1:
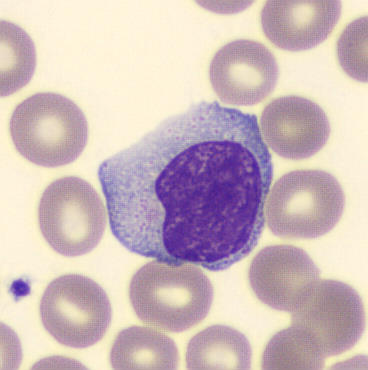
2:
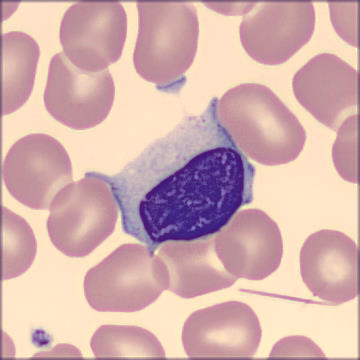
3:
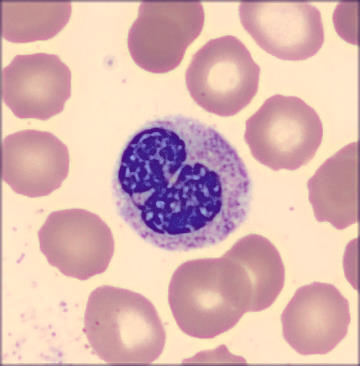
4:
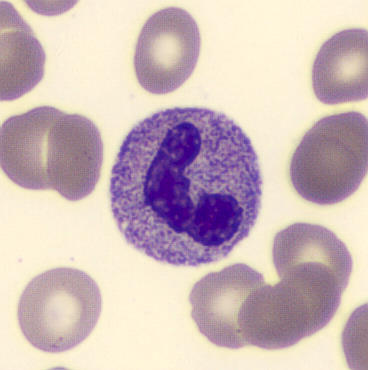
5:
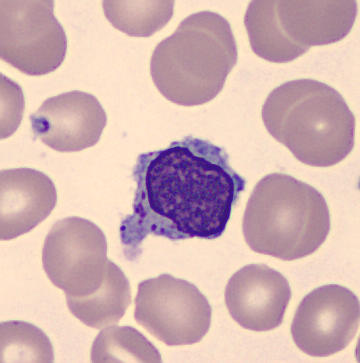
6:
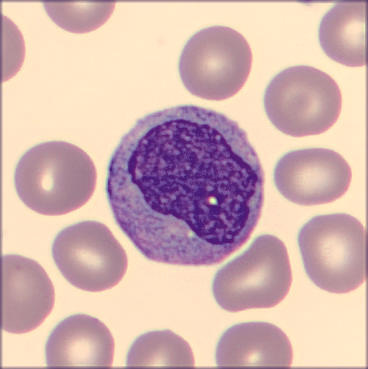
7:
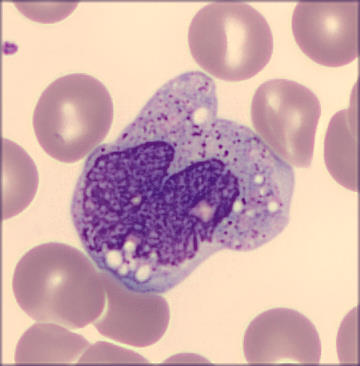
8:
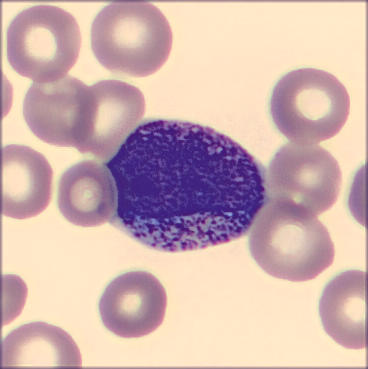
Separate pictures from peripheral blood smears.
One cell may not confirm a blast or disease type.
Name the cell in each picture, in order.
1: hyperbasophilic/activated lymphocyte
2: large granular lymphocyte
3: neutrophil
4: neutrophil
5: large granular lymphocyte
6: monocyte
7: monocyte
8: myelocyte